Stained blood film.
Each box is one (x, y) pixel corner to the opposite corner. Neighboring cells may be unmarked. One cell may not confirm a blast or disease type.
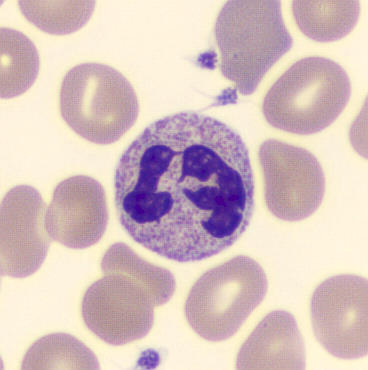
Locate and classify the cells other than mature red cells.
Neutrophil: (112, 110) to (259, 266)